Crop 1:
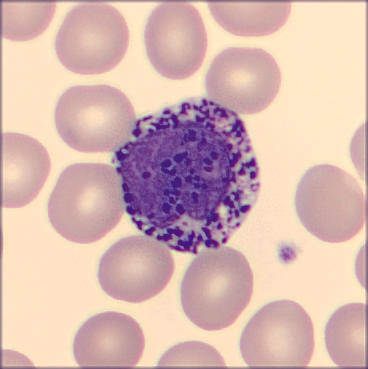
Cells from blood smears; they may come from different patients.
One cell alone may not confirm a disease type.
Basophil.
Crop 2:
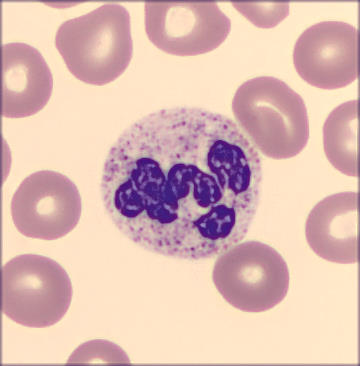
Neutrophil.
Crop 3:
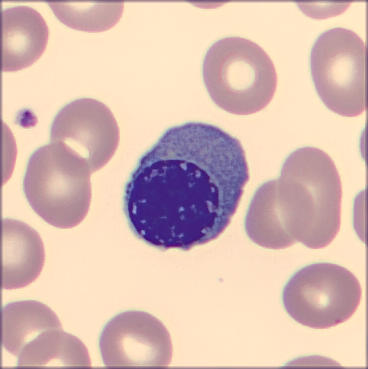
Erythroblast.
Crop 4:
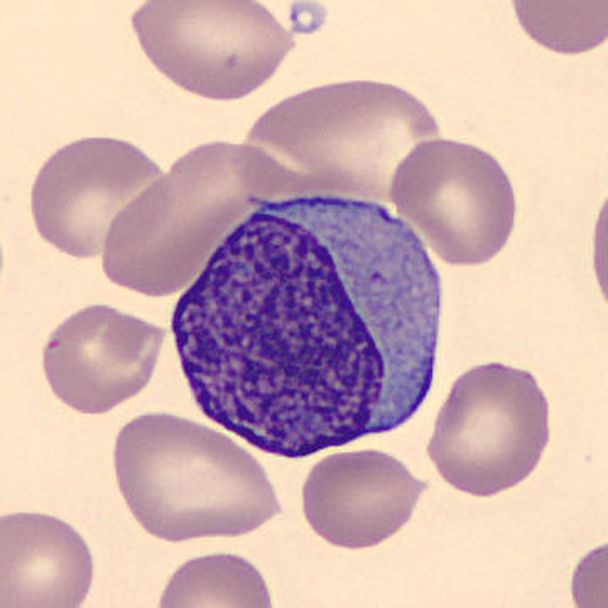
Monoblast.